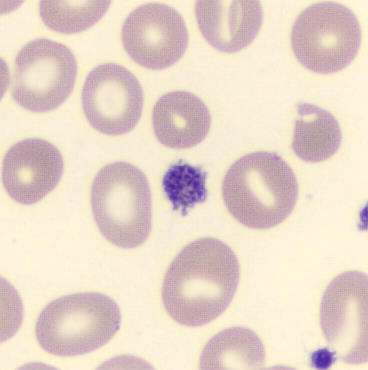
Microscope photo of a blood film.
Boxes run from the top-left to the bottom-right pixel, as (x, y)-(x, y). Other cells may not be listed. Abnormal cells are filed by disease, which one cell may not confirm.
(149, 149)-(214, 221): giant platelet